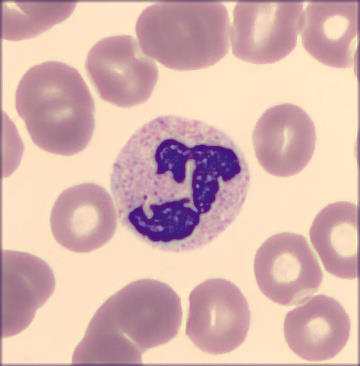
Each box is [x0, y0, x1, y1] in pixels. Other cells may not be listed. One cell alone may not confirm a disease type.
Microscope photo of a blood film.
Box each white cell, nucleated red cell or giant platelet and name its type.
Neutrophil: [108, 114, 250, 255]